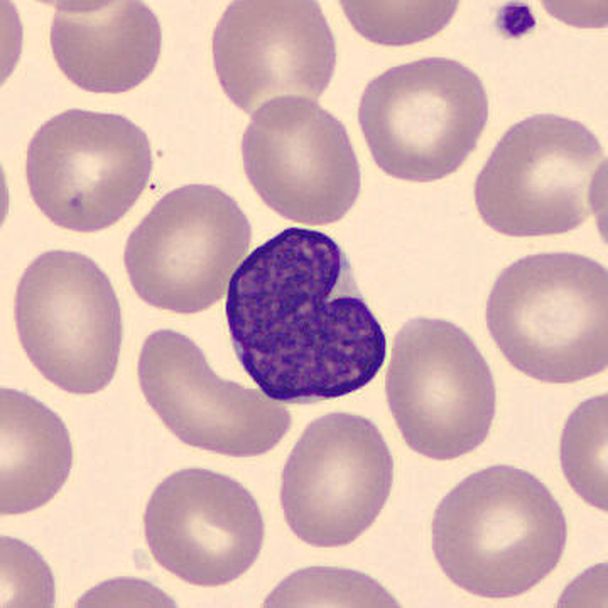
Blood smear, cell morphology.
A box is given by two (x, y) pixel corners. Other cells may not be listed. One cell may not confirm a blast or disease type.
(222, 223)-(386, 405): follicular lymphoma cell